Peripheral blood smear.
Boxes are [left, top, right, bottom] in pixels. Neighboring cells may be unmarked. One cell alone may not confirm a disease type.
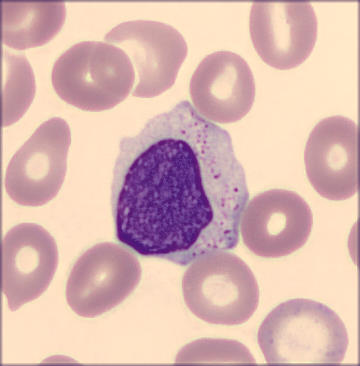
Large granular lymphocyte: [108, 103, 246, 267]